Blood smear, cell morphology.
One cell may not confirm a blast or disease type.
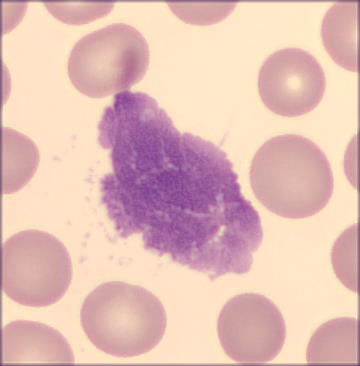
This is a lysed cell.